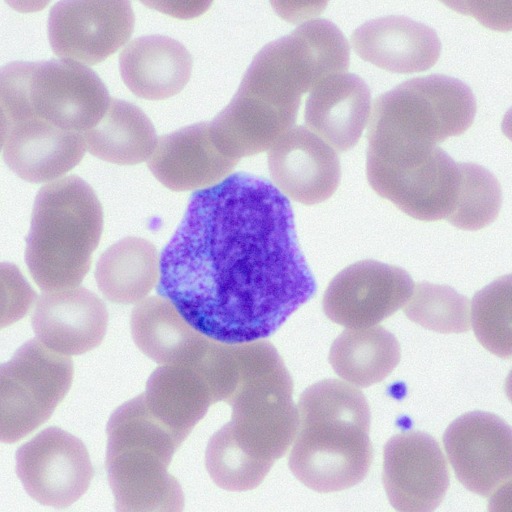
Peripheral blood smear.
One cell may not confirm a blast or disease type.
Classified as a promyelocyte.